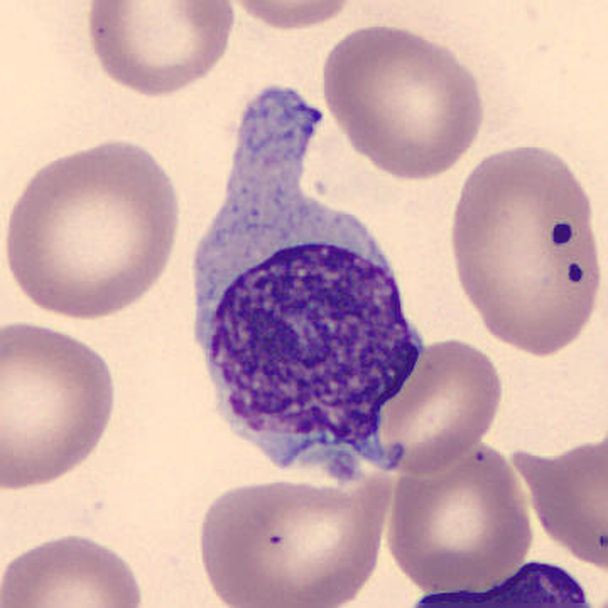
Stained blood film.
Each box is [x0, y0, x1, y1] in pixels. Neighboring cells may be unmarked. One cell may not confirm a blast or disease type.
Myeloblast: [190, 184, 424, 482]